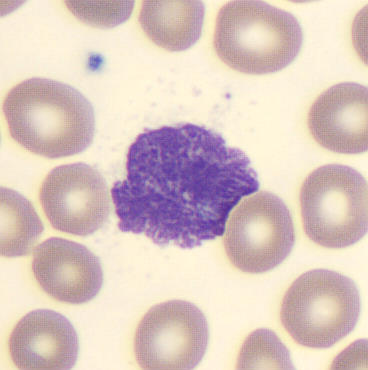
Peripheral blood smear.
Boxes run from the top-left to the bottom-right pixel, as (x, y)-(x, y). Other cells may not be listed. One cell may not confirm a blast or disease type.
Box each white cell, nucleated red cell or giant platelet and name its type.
Lysed cell: (106, 116)-(259, 252)